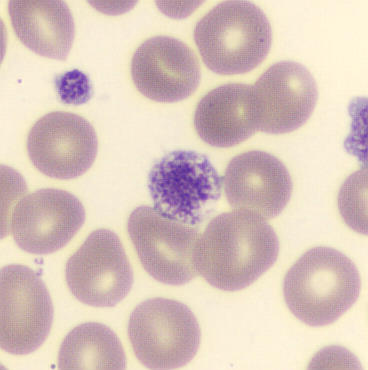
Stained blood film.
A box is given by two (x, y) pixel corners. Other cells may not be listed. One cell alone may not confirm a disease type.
Giant platelet: (144, 149)-(224, 225)